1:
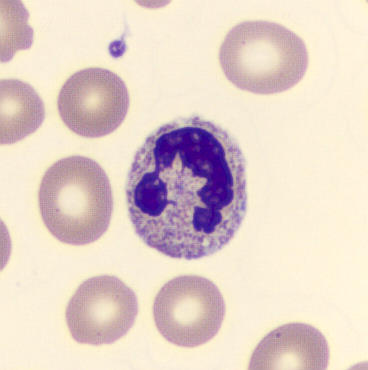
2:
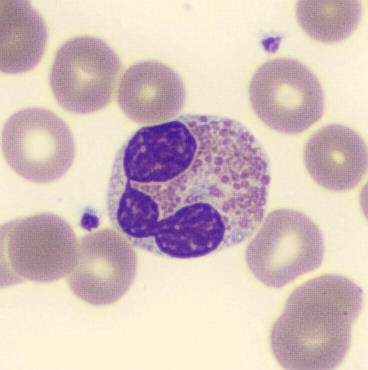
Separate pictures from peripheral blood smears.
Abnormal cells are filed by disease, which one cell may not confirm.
1: neutrophil
2: eosinophil